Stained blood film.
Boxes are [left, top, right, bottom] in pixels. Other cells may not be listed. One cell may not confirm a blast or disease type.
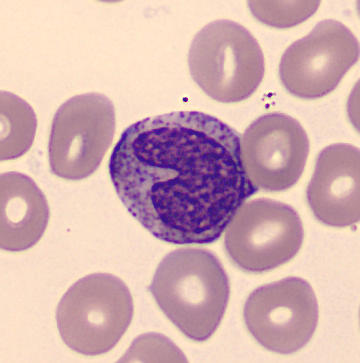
[106, 106, 254, 246]: metamyelocyte